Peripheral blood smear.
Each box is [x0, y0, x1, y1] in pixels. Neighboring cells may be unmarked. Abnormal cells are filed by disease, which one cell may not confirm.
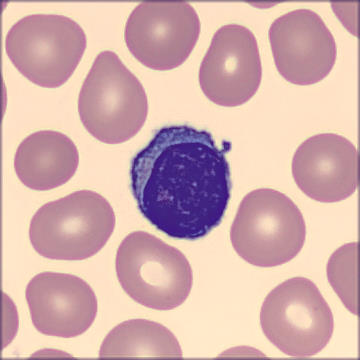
[129, 121, 233, 241]: chronic lymphocytic leukemia cell